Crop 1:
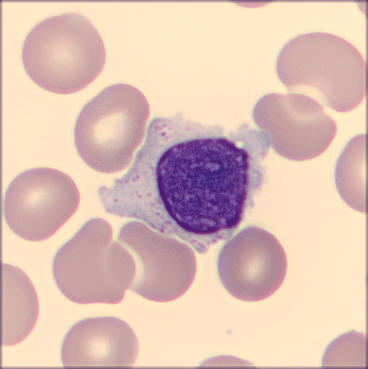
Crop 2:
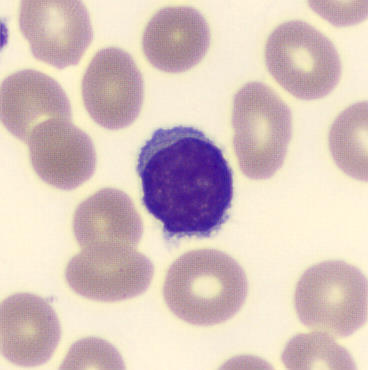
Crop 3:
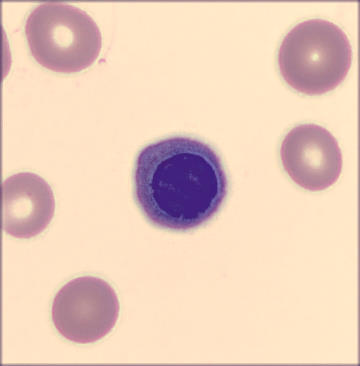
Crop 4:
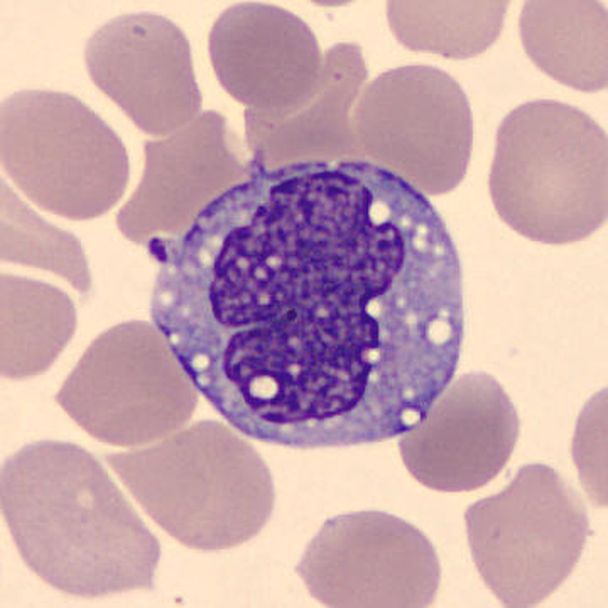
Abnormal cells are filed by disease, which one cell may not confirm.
Cells from blood smears; they may come from different patients.
Crop 1: large granular lymphocyte
Crop 2: marginal zone lymphoma cell
Crop 3: erythroblast
Crop 4: monocyte